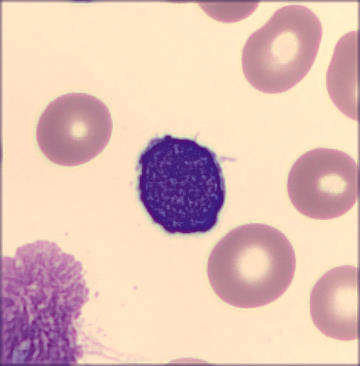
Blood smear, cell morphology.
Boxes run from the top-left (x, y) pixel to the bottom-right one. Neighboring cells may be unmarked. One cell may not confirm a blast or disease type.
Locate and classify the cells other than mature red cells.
Lymphoblast: (133, 133) to (227, 236)